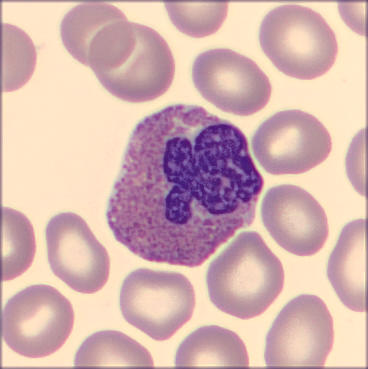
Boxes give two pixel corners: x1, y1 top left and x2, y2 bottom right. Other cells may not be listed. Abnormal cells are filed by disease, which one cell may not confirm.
Stained blood film.
Eosinophil: x1=103 y1=103 x2=263 y2=268